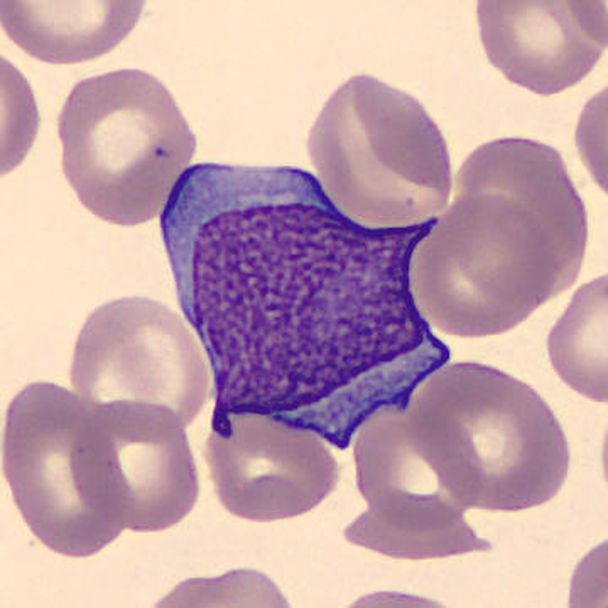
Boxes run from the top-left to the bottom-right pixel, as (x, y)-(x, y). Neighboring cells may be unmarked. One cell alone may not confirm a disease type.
Blood smear, cell morphology.
Myeloblast: (160, 163)-(439, 454)